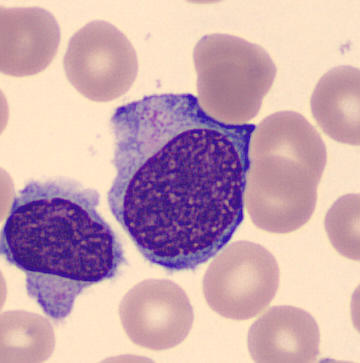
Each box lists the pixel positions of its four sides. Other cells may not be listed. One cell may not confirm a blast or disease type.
Stained blood film.
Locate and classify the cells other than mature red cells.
Lymphocyte: left=1, top=197, right=98, bottom=306
Hyperbasophilic/activated lymphocyte: left=107, top=93, right=254, bottom=272